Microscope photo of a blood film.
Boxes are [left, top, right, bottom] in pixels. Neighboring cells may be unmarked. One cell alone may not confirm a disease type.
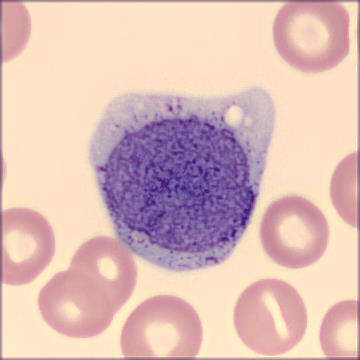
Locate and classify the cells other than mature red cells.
Monoblast: [87, 88, 275, 273]